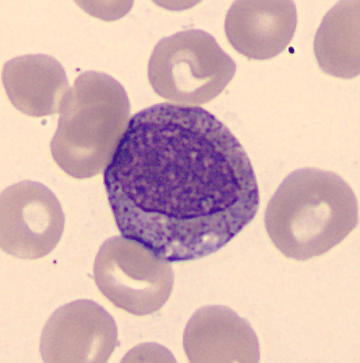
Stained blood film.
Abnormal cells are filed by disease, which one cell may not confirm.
Cell type: myelocyte.